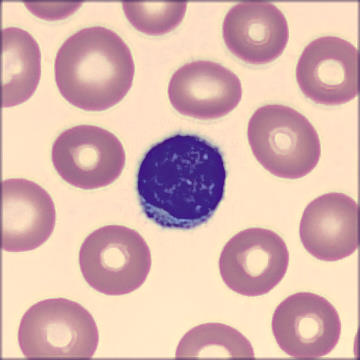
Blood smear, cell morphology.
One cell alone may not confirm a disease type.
Classified as a chronic lymphocytic leukemia cell.